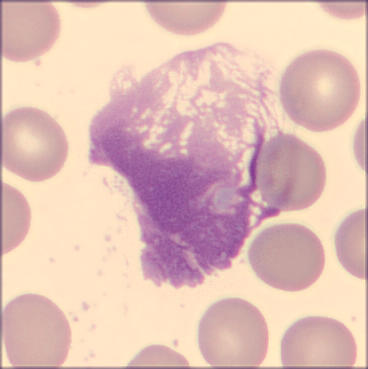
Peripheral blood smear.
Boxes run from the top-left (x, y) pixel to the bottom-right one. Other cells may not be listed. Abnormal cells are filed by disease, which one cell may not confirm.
(87, 43) to (281, 288): lysed cell